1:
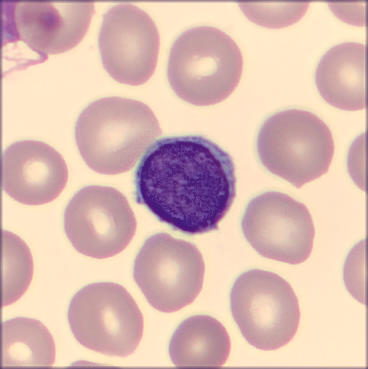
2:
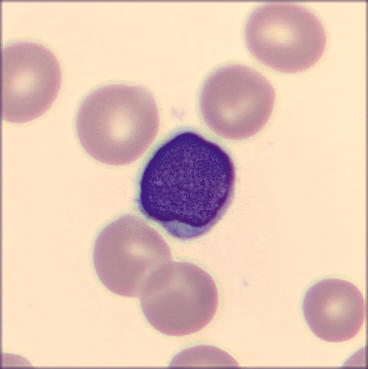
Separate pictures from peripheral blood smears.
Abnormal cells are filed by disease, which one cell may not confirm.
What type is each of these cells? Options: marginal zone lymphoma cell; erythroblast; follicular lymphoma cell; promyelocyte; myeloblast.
1: marginal zone lymphoma cell
2: follicular lymphoma cell